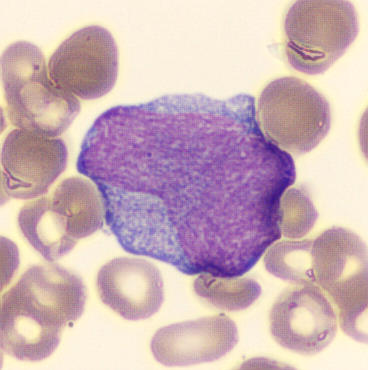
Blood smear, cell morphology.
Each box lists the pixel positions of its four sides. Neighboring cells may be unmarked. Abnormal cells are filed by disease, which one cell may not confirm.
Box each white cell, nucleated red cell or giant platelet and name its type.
Acute promyelocytic leukemia (AML-M3) cell: left=79, top=85, right=295, bottom=281